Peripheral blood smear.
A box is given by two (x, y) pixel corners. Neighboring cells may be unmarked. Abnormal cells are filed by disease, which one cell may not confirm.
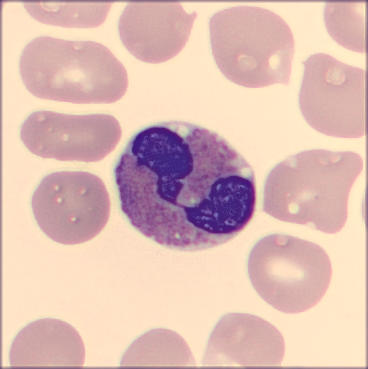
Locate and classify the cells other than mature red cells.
Eosinophil: (112, 118)-(257, 253)